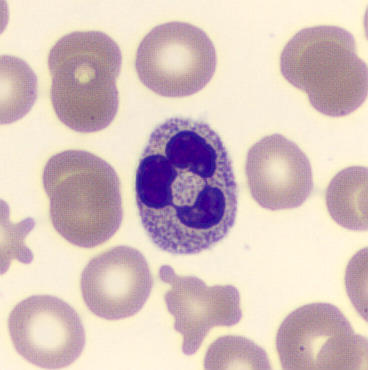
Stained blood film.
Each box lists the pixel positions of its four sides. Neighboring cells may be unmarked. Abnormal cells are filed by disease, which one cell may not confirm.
Neutrophil: left=131, top=114, right=241, bottom=259